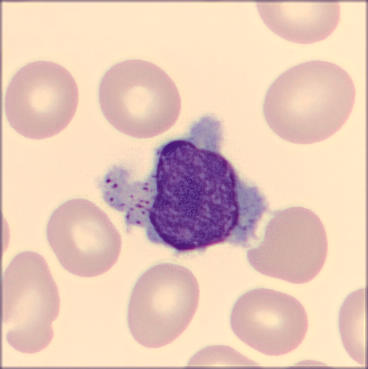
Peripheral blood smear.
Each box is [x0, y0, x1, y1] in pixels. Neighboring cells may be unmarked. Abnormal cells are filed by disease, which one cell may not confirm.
Large granular lymphocyte: [124, 115, 265, 256]